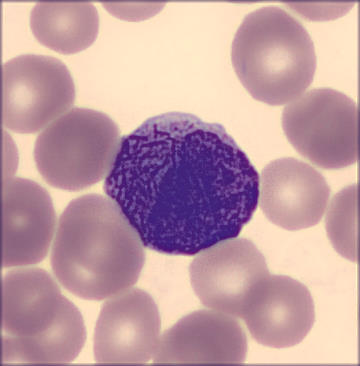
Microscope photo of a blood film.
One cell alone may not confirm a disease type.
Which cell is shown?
The cell is an acute promyelocytic leukemia (AML-M3) cell.